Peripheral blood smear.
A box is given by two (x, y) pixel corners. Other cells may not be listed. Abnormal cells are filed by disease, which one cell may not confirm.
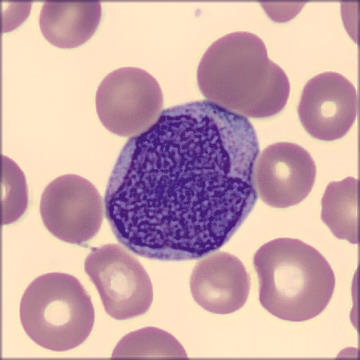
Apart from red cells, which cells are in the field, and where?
Acute promyelocytic leukemia (AML-M3) cell: (103, 100)-(262, 262)